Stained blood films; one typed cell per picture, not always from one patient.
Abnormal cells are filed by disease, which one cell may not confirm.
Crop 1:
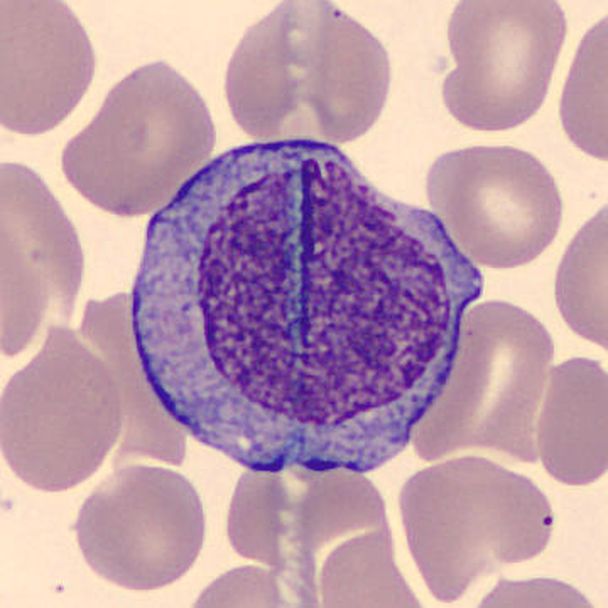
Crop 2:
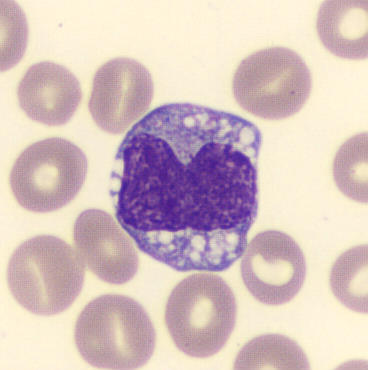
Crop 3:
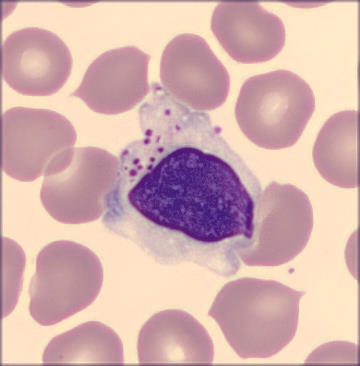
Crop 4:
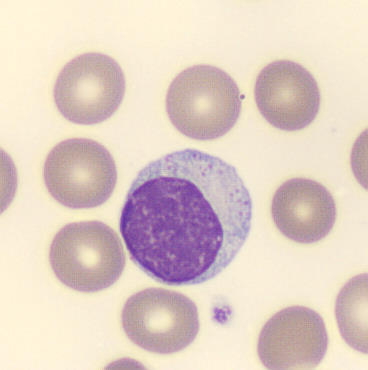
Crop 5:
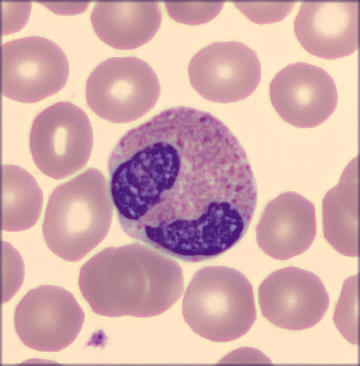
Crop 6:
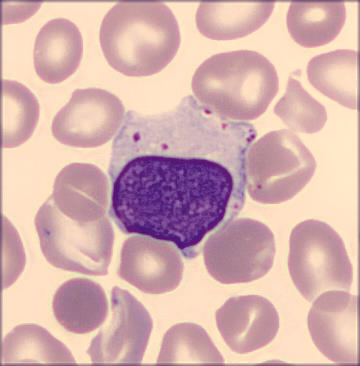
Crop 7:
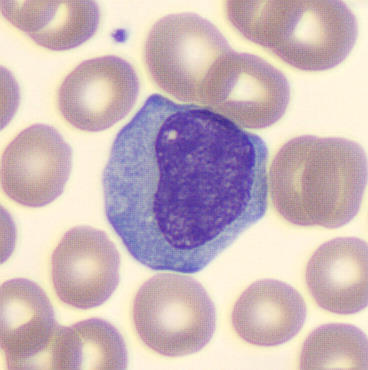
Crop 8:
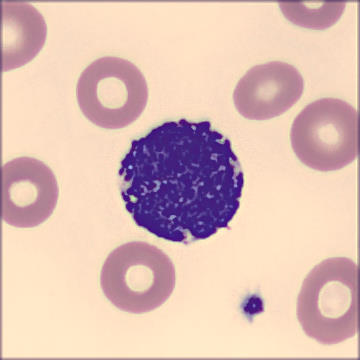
Crop 1: monoblast
Crop 2: monocyte
Crop 3: large granular lymphocyte
Crop 4: large granular lymphocyte
Crop 5: eosinophil
Crop 6: large granular lymphocyte
Crop 7: hyperbasophilic/activated lymphocyte
Crop 8: basophil